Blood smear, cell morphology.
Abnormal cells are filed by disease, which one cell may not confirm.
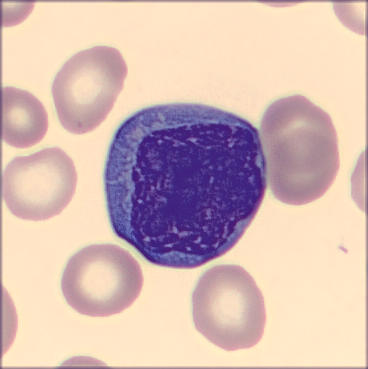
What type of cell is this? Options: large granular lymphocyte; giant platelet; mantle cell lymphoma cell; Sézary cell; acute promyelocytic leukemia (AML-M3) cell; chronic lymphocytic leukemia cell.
The cell is a large granular lymphocyte.